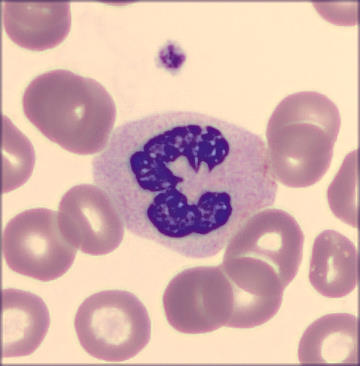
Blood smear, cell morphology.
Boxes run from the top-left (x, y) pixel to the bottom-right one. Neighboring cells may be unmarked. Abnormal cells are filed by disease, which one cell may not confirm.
(93, 106) to (275, 258): neutrophil